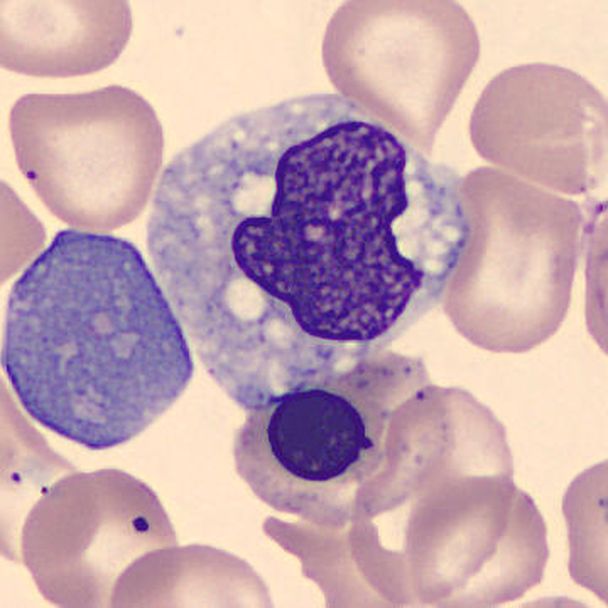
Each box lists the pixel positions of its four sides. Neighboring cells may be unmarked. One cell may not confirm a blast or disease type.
Stained blood film.
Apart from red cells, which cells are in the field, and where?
Monocyte: left=133, top=78, right=485, bottom=370
Erythroblast: left=232, top=344, right=432, bottom=526